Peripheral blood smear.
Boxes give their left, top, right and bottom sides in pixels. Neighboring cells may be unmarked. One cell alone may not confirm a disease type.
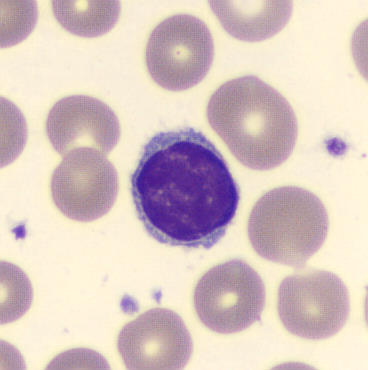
Chronic lymphocytic leukemia cell: left=127, top=124, right=241, bottom=250